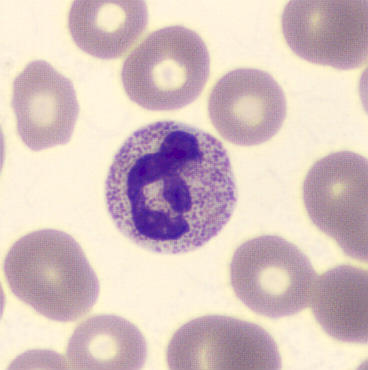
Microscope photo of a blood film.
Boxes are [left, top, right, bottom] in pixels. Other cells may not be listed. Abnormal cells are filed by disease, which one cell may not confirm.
[103, 117, 240, 258]: neutrophil